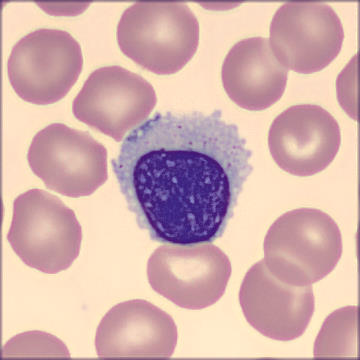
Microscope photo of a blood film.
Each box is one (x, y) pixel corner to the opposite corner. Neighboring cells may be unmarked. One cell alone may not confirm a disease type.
(114, 108) to (251, 248): large granular lymphocyte